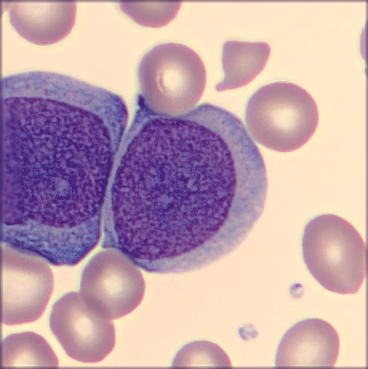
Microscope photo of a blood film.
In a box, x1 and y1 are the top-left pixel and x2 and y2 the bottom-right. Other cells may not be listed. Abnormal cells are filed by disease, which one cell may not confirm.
x1=0 y1=70 x2=128 y2=268: monoblast
x1=102 y1=101 x2=269 y2=274: monoblast